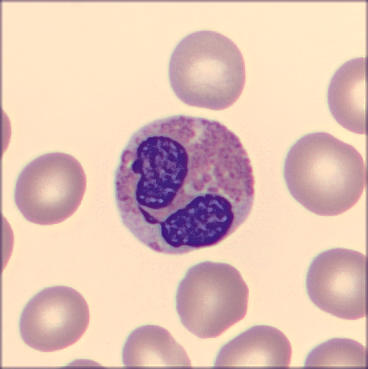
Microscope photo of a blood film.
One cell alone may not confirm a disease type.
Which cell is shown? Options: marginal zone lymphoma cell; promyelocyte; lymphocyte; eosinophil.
The cell is an eosinophil.